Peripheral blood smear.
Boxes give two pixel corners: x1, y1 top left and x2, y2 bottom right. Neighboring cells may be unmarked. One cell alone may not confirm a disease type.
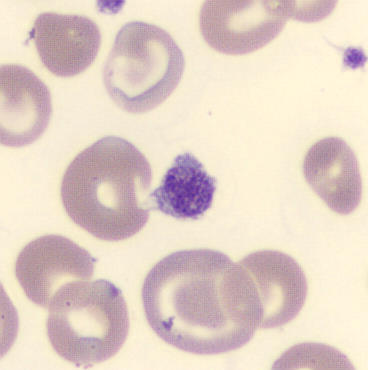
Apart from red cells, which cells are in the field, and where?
Giant platelet: x1=143 y1=145 x2=206 y2=215